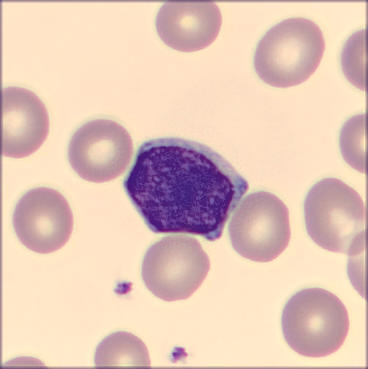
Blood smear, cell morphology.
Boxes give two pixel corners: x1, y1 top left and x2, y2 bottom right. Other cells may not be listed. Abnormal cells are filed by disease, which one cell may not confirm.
x1=122 y1=135 x2=246 y2=240: chronic lymphocytic leukemia cell